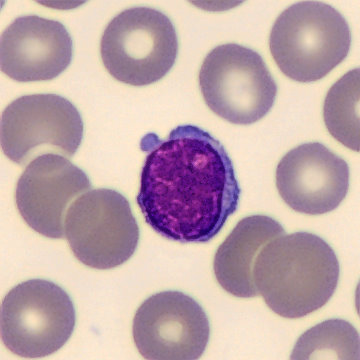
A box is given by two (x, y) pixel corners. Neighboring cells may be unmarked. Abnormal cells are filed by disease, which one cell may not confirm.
Stained blood film.
Lymphocyte: (134, 121)-(243, 245)